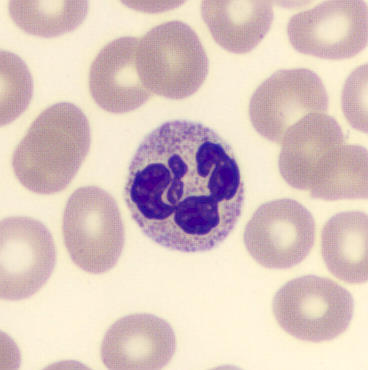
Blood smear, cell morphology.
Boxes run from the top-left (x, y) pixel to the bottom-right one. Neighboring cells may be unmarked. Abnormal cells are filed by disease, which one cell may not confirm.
Neutrophil: (123, 117) to (247, 255)